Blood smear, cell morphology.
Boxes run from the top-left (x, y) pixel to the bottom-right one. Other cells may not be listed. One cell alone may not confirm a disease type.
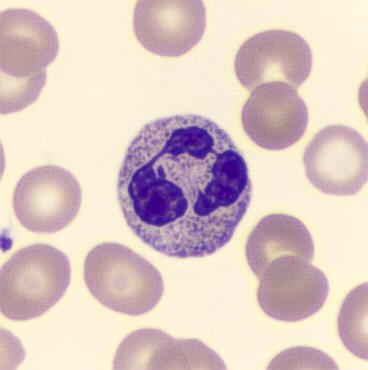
(114, 111) to (255, 261): neutrophil